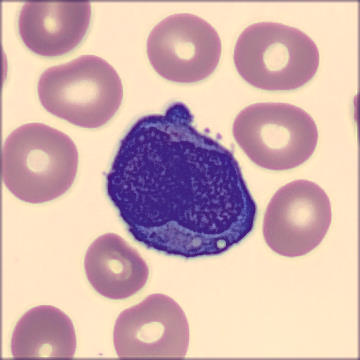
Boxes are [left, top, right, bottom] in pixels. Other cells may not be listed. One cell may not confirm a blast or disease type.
Stained blood film.
[103, 102, 257, 261]: acute promyelocytic leukemia (AML-M3) cell